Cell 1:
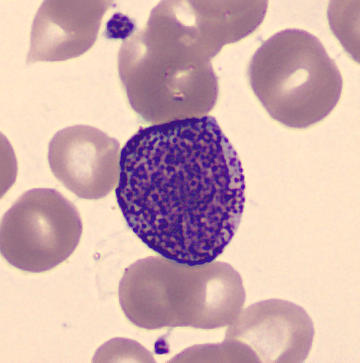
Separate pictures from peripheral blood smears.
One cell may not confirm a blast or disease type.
Myelocyte.
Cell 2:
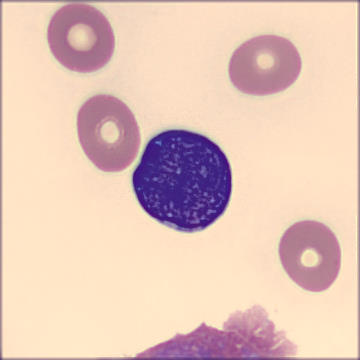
Lymphoblast.
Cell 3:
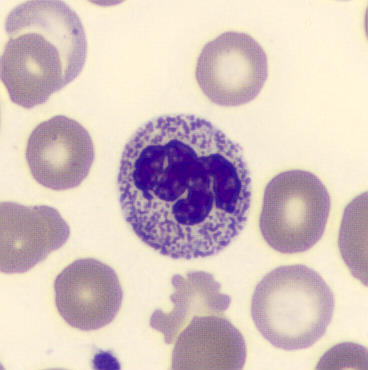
Neutrophil.
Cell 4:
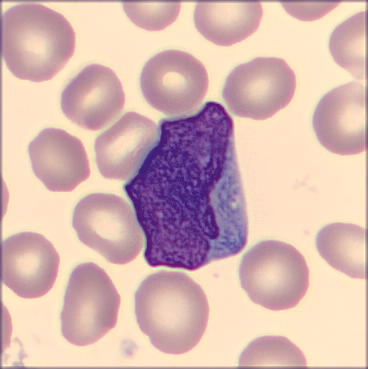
Lymphoblast.